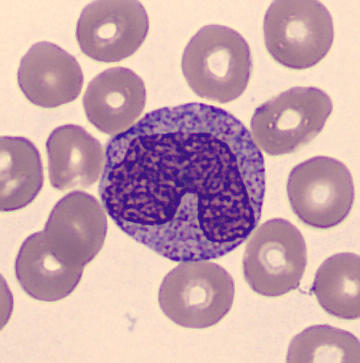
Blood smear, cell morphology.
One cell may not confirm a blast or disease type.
The cell is a metamyelocyte.